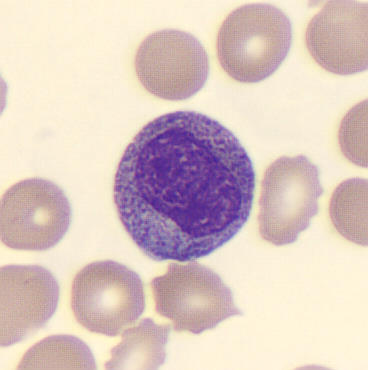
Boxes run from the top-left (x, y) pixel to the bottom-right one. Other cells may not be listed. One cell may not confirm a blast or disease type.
Blood smear, cell morphology.
Myelocyte: (110, 107) to (260, 266)